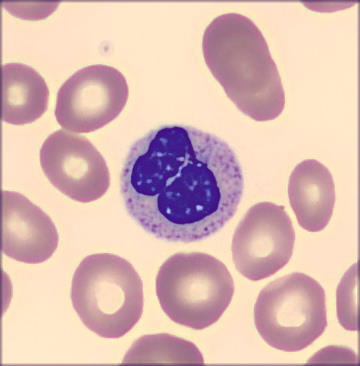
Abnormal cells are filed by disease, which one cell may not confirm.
Blood smear, cell morphology.
Cell type: neutrophil.